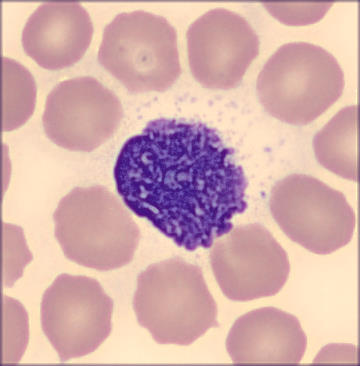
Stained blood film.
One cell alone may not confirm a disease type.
Lysed cell.